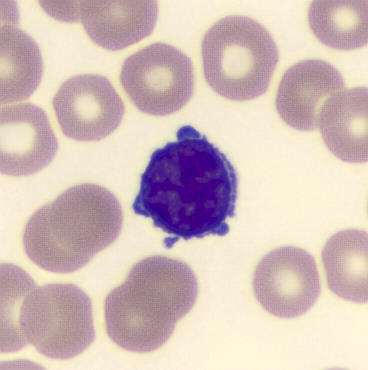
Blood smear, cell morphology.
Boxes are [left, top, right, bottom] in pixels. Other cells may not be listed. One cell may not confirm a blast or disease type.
Lymphocyte: [133, 121, 241, 242]